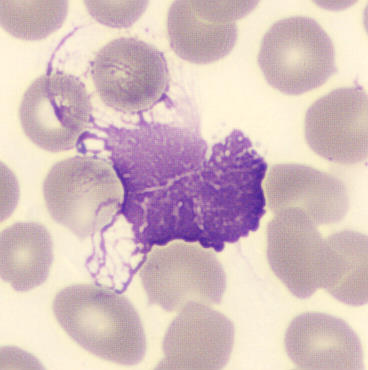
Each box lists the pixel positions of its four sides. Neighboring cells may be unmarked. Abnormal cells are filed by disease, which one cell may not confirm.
Stained blood film.
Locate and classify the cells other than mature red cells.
Lysed cell: left=105, top=91, right=282, bottom=248